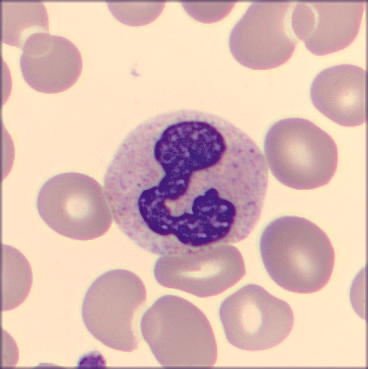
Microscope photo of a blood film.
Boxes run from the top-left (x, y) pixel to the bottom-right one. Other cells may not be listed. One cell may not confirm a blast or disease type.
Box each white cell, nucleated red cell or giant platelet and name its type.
Neutrophil: (103, 106) to (269, 258)